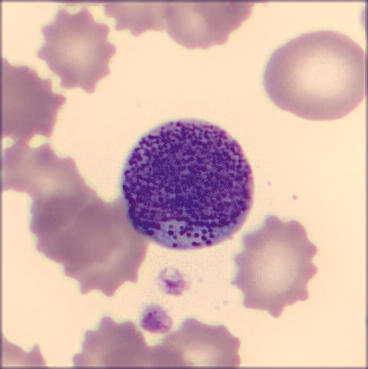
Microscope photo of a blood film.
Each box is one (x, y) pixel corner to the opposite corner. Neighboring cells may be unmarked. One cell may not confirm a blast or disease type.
(117, 116) to (256, 252): myelocyte